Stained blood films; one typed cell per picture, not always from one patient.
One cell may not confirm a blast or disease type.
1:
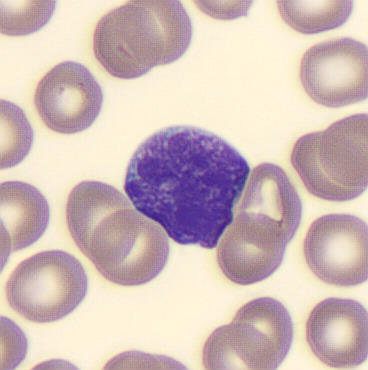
Lymphoblast.
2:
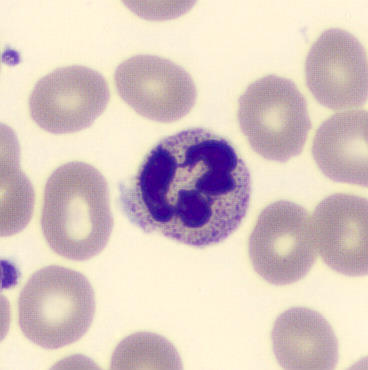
Neutrophil.
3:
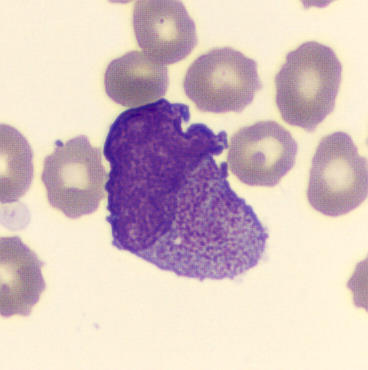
Acute promyelocytic leukemia (AML-M3) cell.